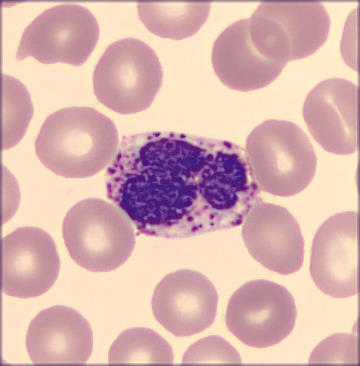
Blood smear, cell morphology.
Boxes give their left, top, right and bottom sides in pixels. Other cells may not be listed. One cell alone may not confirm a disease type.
Basophil: left=103, top=128, right=257, bottom=240